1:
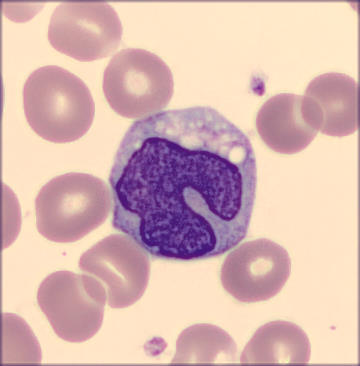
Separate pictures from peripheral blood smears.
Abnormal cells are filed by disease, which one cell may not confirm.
Monocyte.
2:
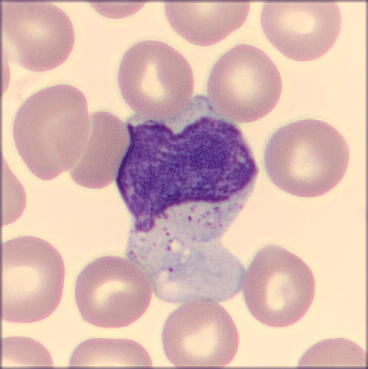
Large granular lymphocyte.